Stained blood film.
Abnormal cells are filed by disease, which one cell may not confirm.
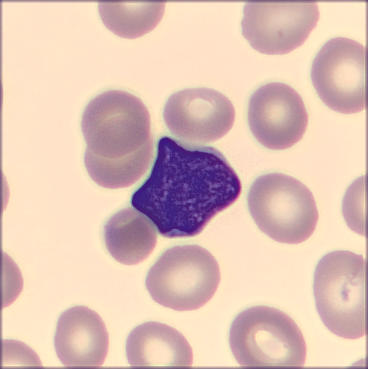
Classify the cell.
Chronic lymphocytic leukemia cell.